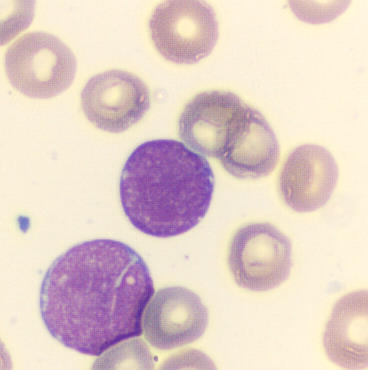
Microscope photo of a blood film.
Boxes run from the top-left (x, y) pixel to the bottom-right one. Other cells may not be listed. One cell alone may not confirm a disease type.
(36, 235) to (155, 358): lymphoblast
(117, 135) to (216, 241): lymphoblast